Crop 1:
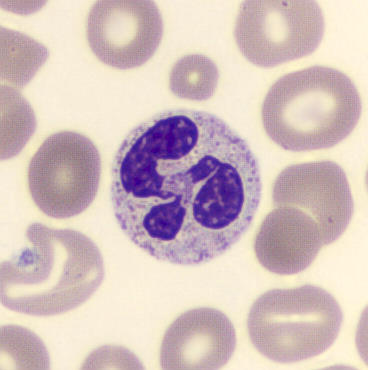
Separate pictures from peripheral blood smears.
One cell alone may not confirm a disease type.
Neutrophil.
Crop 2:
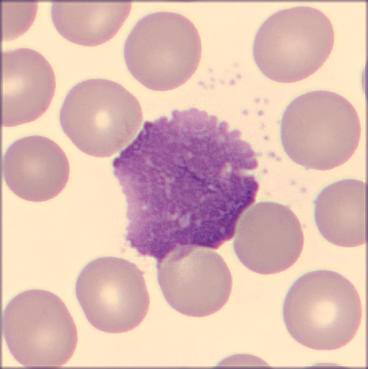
Lysed cell.
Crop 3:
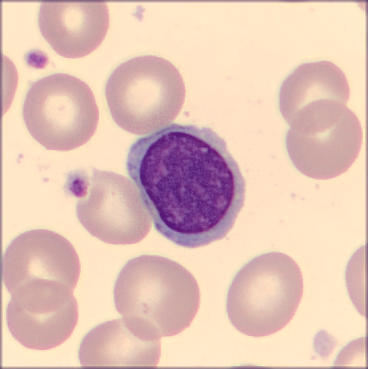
Lymphocyte.
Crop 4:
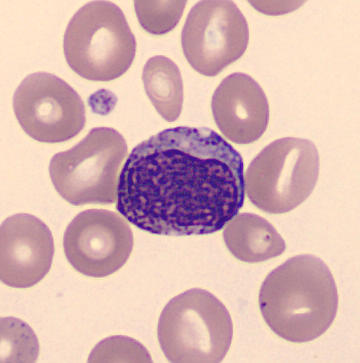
Myelocyte.
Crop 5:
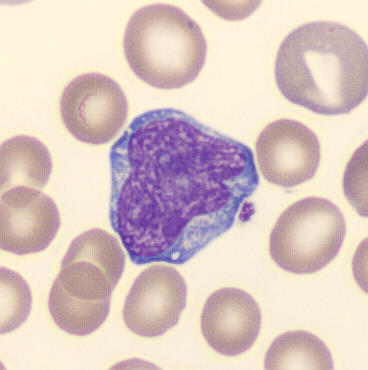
Hyperbasophilic/activated lymphocyte.
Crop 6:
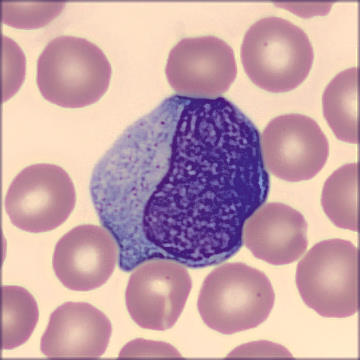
Hyperbasophilic/activated lymphocyte.
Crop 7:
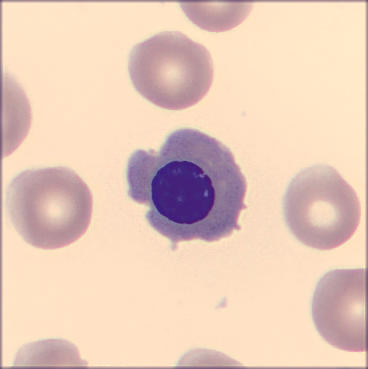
Erythroblast.
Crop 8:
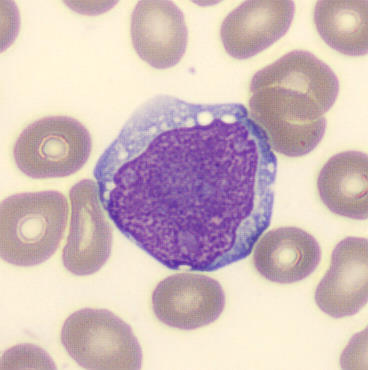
Myeloblast.